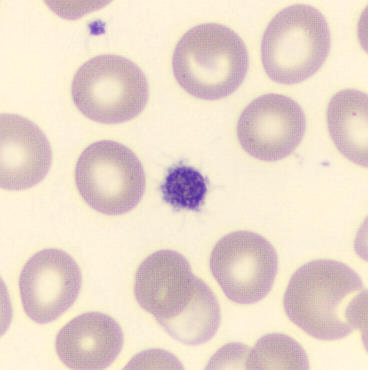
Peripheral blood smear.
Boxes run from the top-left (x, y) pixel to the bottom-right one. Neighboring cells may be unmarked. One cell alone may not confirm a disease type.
Giant platelet: (146, 149) to (214, 224)